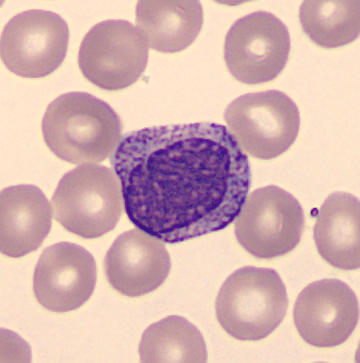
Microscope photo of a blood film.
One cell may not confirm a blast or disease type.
Classified as a myelocyte.